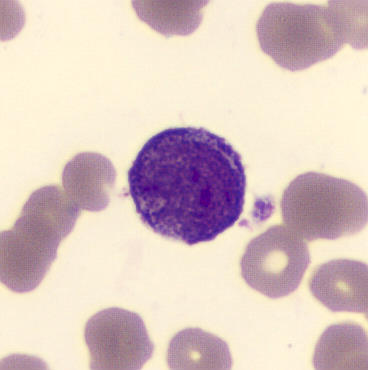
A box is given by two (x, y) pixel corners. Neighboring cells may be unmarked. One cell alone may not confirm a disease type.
Blood smear, cell morphology.
Acute promyelocytic leukemia (AML-M3) cell: (126, 123)-(248, 246)